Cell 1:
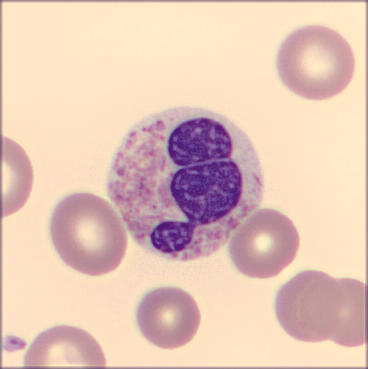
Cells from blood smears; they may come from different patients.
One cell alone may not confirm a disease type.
Eosinophil.
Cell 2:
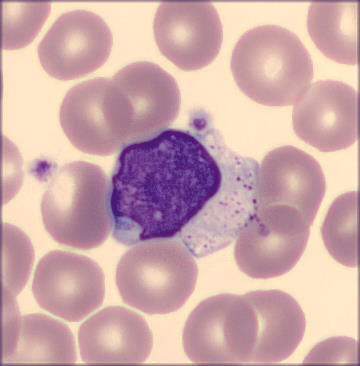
Large granular lymphocyte.
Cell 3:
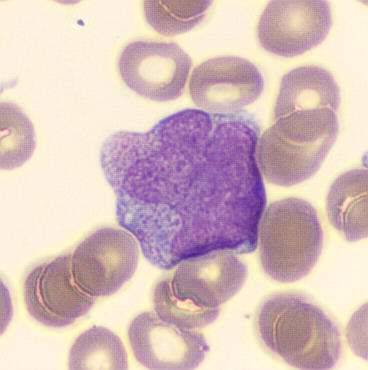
Acute promyelocytic leukemia (AML-M3) cell.
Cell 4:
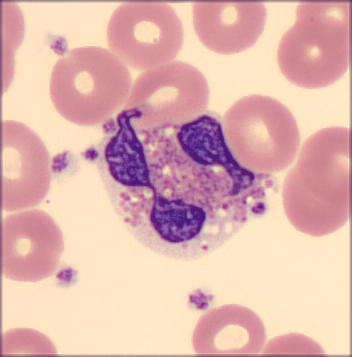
Eosinophil.
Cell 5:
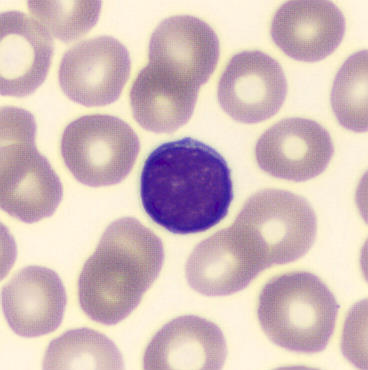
Marginal zone lymphoma cell.
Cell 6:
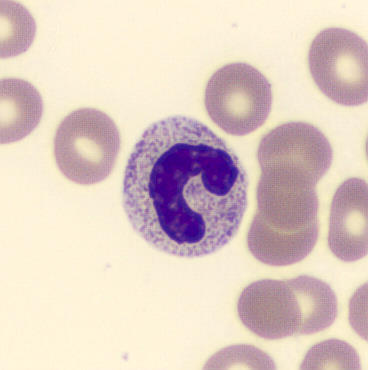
Neutrophil.
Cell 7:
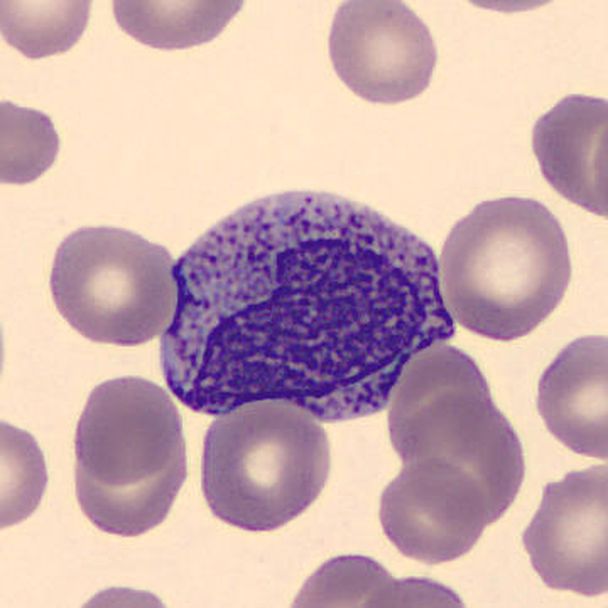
Metamyelocyte.
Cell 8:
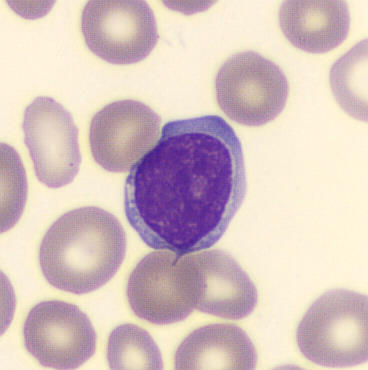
Lymphocyte.